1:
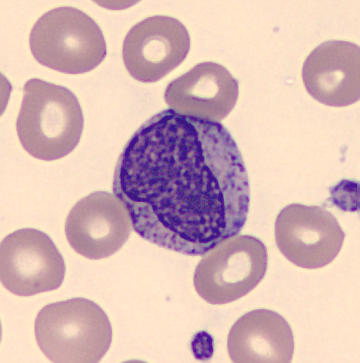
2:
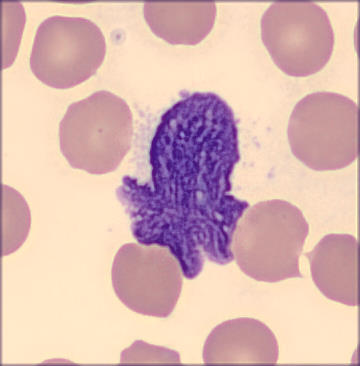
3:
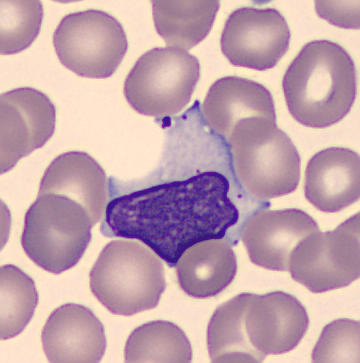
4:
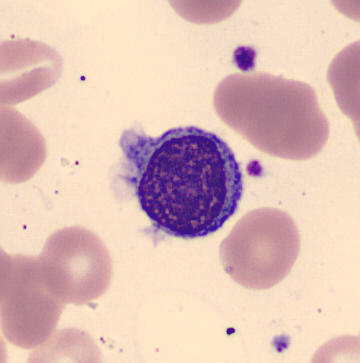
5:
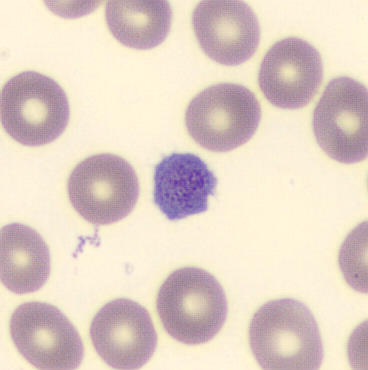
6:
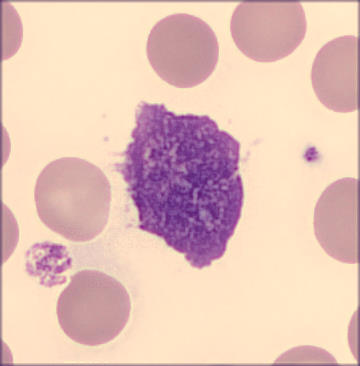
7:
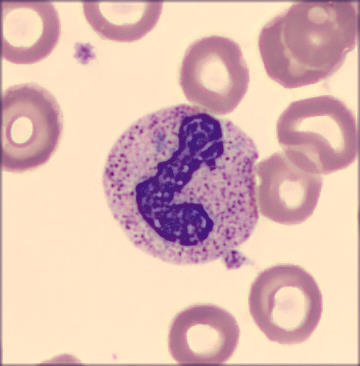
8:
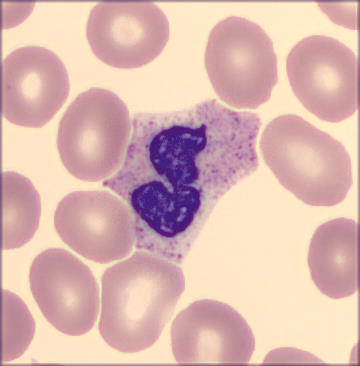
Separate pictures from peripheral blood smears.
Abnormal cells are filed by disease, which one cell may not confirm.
1: metamyelocyte
2: lysed cell
3: large granular lymphocyte
4: marginal zone lymphoma cell
5: giant platelet
6: lysed cell
7: neutrophil
8: neutrophil